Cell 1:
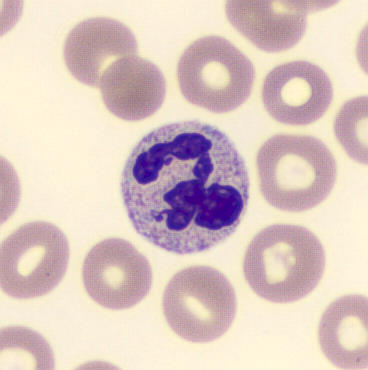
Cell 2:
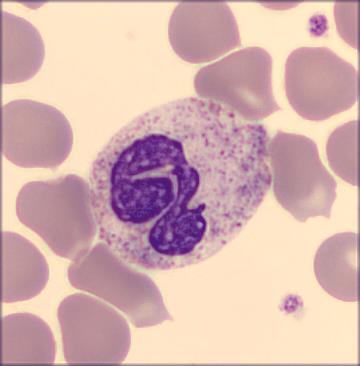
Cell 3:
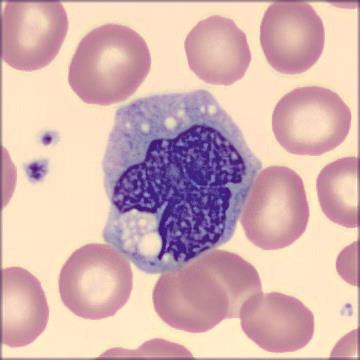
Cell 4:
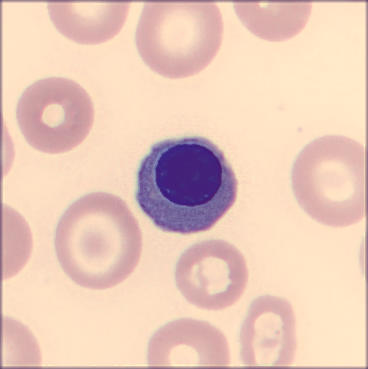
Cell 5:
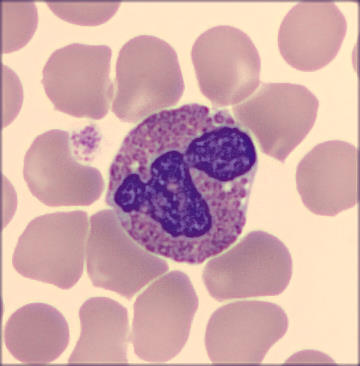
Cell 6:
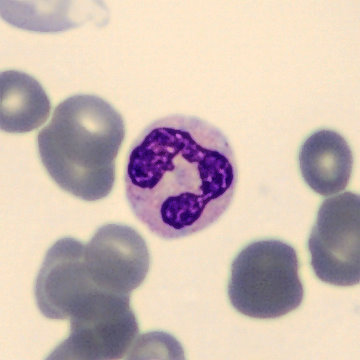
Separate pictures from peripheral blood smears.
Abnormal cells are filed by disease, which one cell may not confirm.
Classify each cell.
Cell 1: neutrophil
Cell 2: neutrophil
Cell 3: monocyte
Cell 4: erythroblast
Cell 5: eosinophil
Cell 6: neutrophil